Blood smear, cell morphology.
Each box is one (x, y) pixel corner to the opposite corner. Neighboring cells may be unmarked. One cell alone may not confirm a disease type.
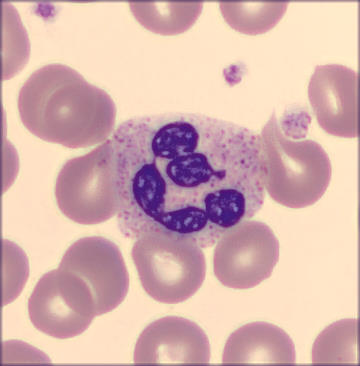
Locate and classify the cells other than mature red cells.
Neutrophil: (108, 107) to (266, 250)